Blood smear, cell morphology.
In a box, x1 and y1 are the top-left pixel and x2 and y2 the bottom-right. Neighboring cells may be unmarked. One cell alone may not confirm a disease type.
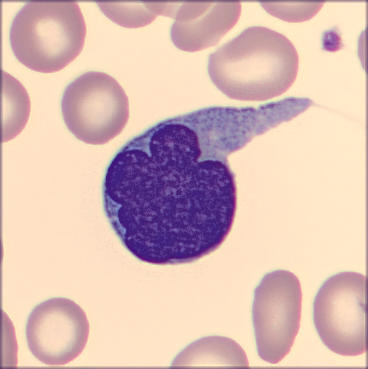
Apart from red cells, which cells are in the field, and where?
Sézary cell: x1=100 y1=106 x2=240 y2=268